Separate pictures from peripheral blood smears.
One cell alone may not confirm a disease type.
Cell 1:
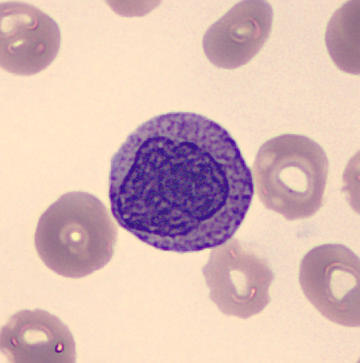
Acute promyelocytic leukemia (AML-M3) cell.
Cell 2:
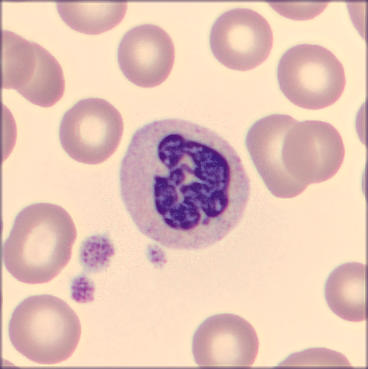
Neutrophil.
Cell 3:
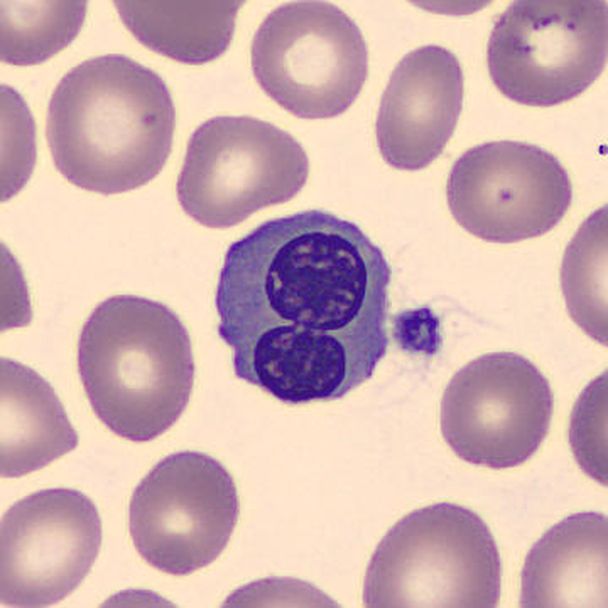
Erythroblast.
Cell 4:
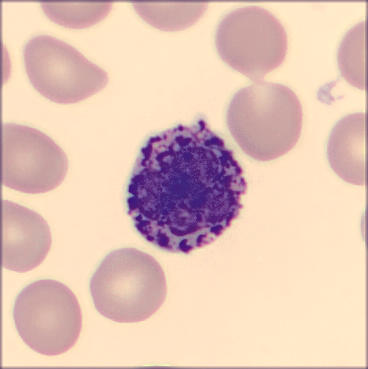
Basophil.
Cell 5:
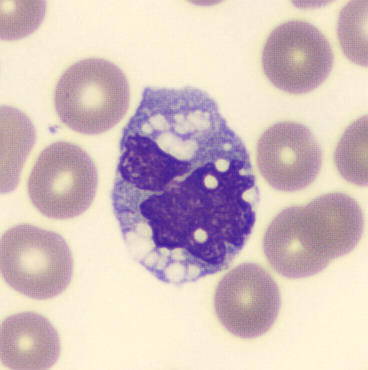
Monocyte.
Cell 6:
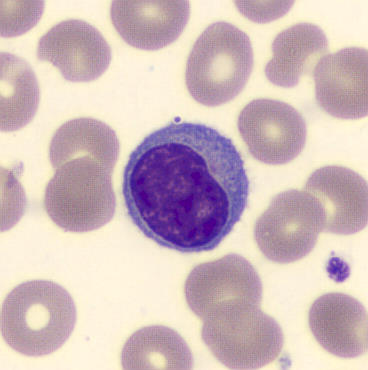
Lymphocyte.